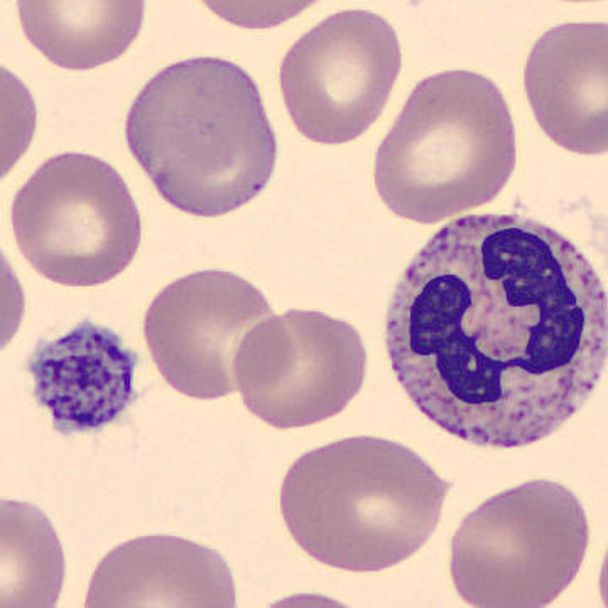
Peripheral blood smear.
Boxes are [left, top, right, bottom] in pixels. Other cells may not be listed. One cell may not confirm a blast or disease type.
Neutrophil: [382, 204, 608, 452]